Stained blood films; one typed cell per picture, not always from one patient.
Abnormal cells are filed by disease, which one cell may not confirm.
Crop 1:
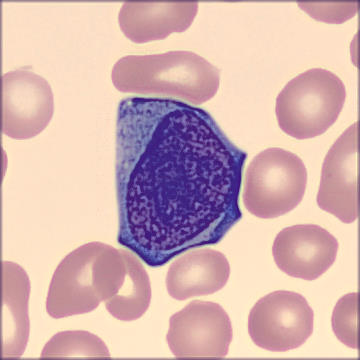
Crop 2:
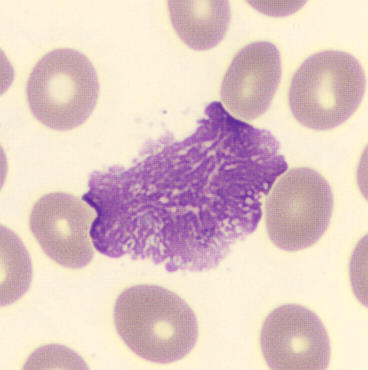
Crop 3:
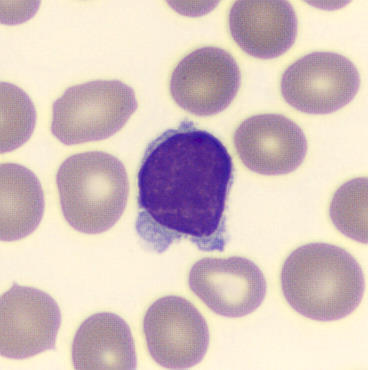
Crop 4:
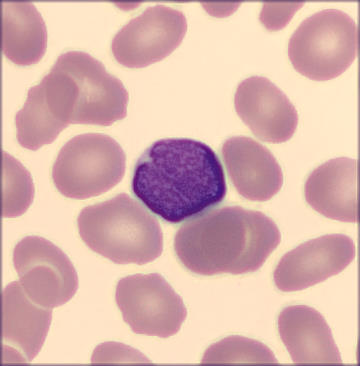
Crop 1: lymphoblast
Crop 2: lysed cell
Crop 3: lymphocyte
Crop 4: lymphoblast